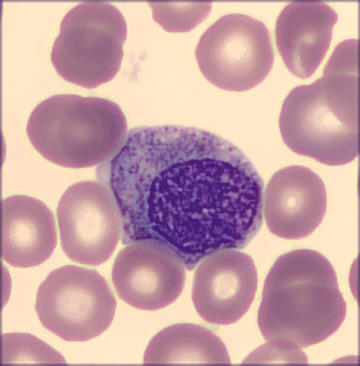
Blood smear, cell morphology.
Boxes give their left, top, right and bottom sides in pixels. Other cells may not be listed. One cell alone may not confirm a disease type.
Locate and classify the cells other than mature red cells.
Myelocyte: left=104, top=120, right=264, bottom=271